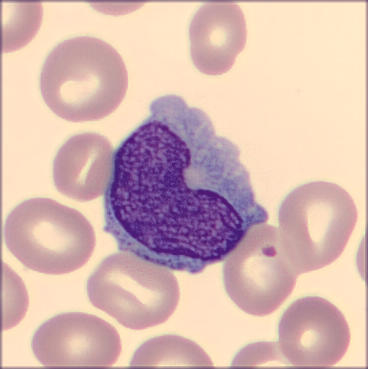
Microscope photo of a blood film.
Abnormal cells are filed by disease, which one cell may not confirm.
Marginal zone lymphoma cell.